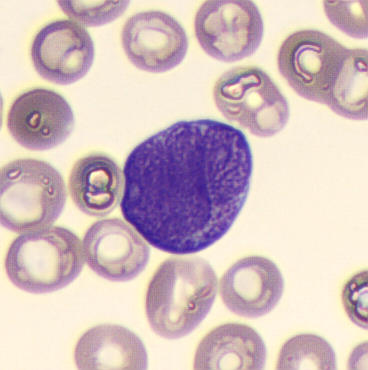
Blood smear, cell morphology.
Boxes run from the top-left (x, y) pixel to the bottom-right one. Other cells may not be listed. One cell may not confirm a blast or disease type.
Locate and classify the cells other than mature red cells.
Acute promyelocytic leukemia (AML-M3) cell: (116, 112) to (261, 259)